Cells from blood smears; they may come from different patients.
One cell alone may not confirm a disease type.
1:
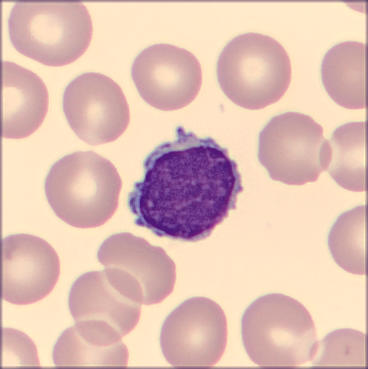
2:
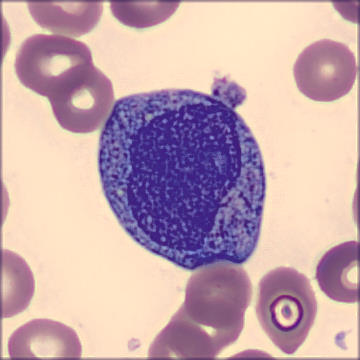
1: lymphocyte
2: acute promyelocytic leukemia (AML-M3) cell